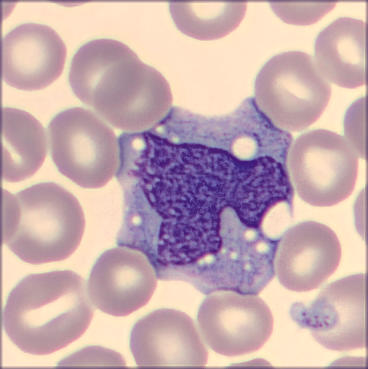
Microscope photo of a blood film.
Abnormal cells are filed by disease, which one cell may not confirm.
Monocyte.